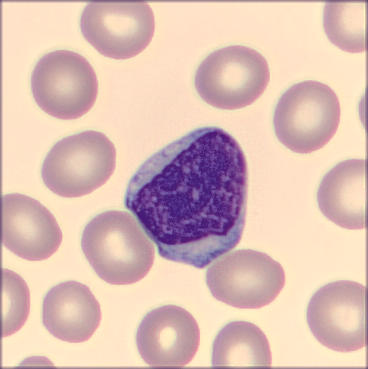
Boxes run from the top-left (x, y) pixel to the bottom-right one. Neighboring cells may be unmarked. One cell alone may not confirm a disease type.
Stained blood film.
(123, 123) to (249, 268): chronic lymphocytic leukemia cell